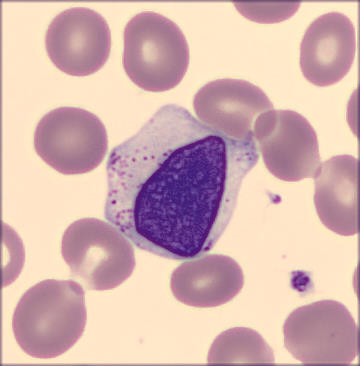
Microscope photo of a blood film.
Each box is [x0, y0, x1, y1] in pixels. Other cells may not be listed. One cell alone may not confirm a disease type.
Large granular lymphocyte: [103, 103, 251, 261]